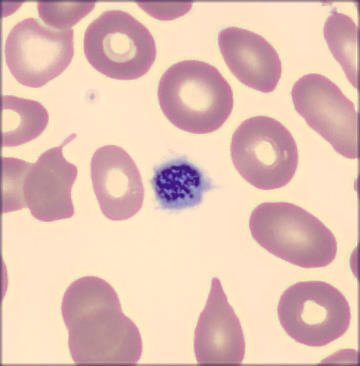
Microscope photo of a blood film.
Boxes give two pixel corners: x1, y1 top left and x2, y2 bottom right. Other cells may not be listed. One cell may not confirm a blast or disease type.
Giant platelet: x1=148 y1=156 x2=211 y2=213